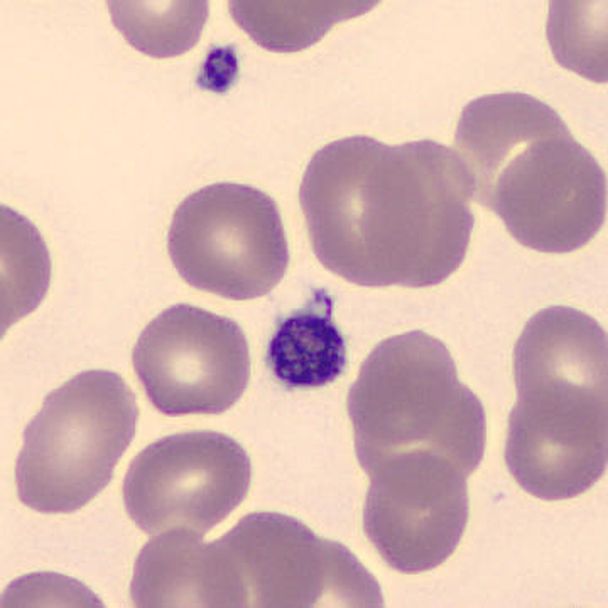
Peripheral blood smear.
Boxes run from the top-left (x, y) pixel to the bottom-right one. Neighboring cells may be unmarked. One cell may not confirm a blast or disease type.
Giant platelet: (218, 317) to (442, 393)